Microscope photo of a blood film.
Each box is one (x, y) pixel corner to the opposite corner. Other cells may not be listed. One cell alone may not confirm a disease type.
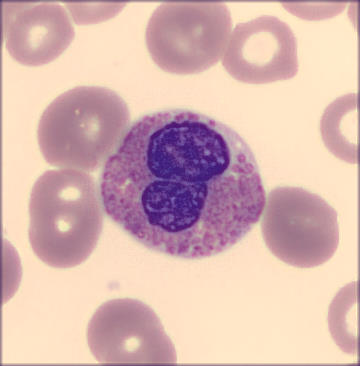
Eosinophil: (99, 104) to (265, 259)